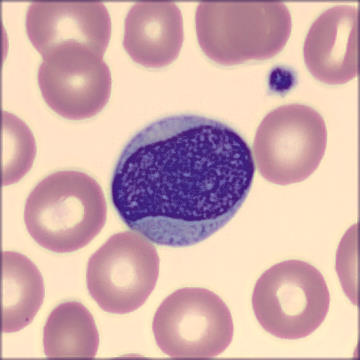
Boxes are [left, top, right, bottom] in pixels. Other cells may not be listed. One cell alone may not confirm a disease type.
Stained blood film.
Myeloblast: [109, 112, 257, 250]